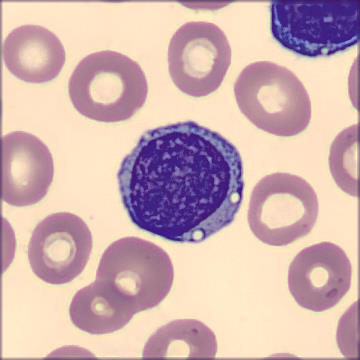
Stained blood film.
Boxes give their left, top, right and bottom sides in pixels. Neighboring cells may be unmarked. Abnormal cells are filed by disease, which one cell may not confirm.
Lymphocyte: left=116, top=118, right=247, bottom=245